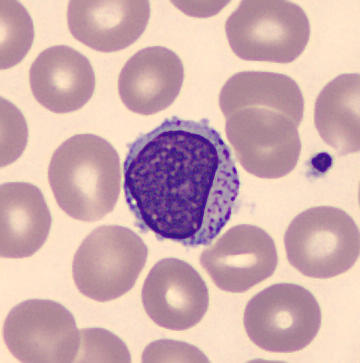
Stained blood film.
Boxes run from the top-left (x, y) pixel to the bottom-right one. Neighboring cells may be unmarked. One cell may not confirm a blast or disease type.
Large granular lymphocyte: (121, 115) to (240, 246)